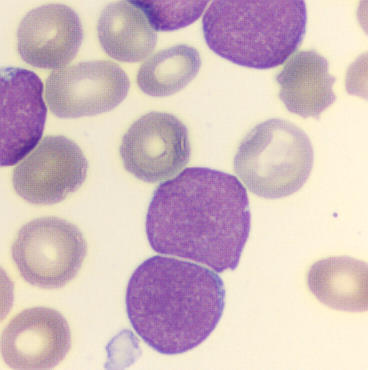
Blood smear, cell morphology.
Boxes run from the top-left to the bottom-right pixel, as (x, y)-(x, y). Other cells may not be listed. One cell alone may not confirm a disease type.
(0, 65)-(43, 156): lymphoblast
(123, 253)-(228, 354): lymphoblast
(144, 163)-(252, 275): lymphoblast
(209, 0)-(299, 60): lymphoblast
4 cells are marked: lymphoblast (4).